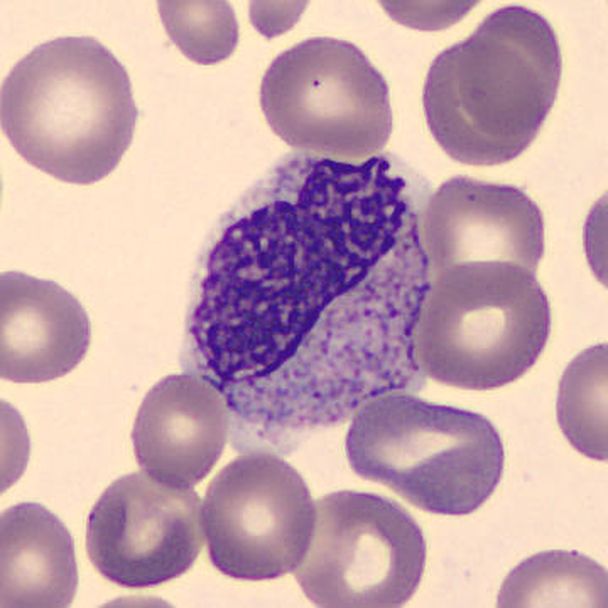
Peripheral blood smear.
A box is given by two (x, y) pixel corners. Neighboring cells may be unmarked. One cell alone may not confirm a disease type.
Metamyelocyte: (180, 147)-(436, 440)